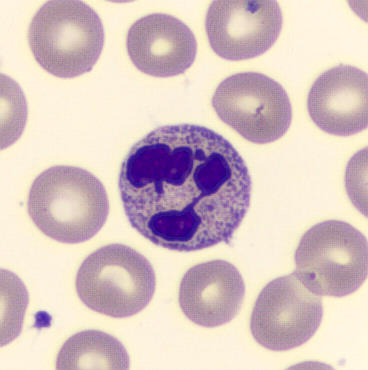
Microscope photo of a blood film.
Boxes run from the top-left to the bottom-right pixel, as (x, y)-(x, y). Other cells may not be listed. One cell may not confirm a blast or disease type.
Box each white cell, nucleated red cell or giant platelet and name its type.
Neutrophil: (115, 120)-(255, 255)